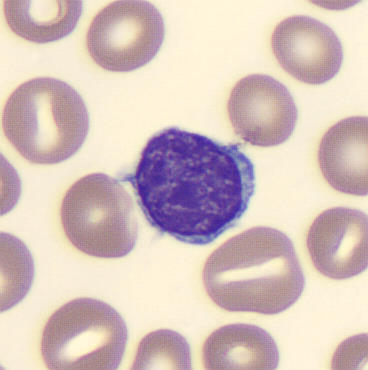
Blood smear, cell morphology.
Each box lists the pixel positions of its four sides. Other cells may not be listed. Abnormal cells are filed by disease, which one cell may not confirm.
Chronic lymphocytic leukemia cell: left=130, top=123, right=259, bottom=247